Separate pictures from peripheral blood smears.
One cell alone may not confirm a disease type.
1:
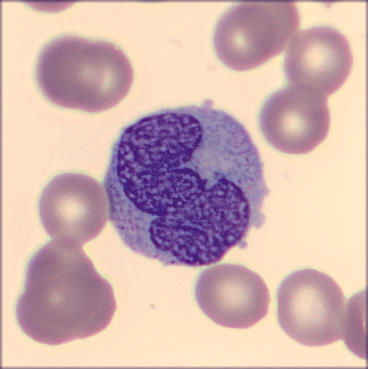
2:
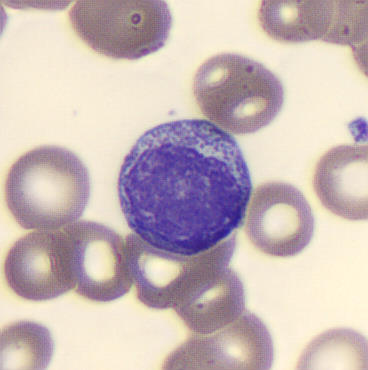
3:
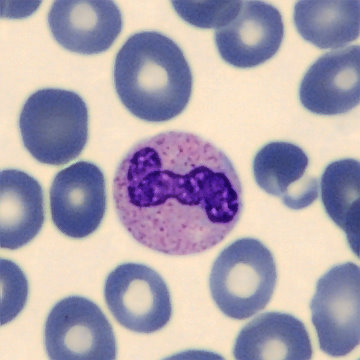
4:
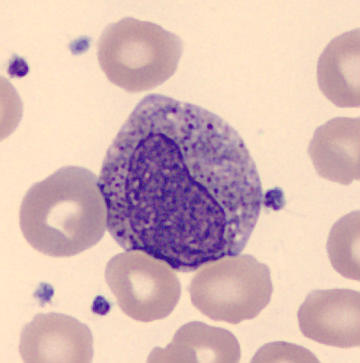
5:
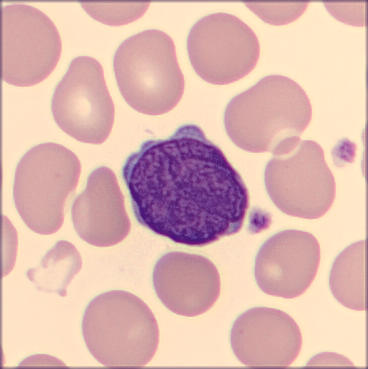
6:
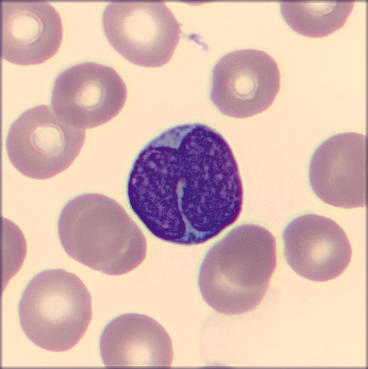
1: monocyte
2: myelocyte
3: neutrophil
4: myelocyte
5: Sézary cell
6: lymphoblast